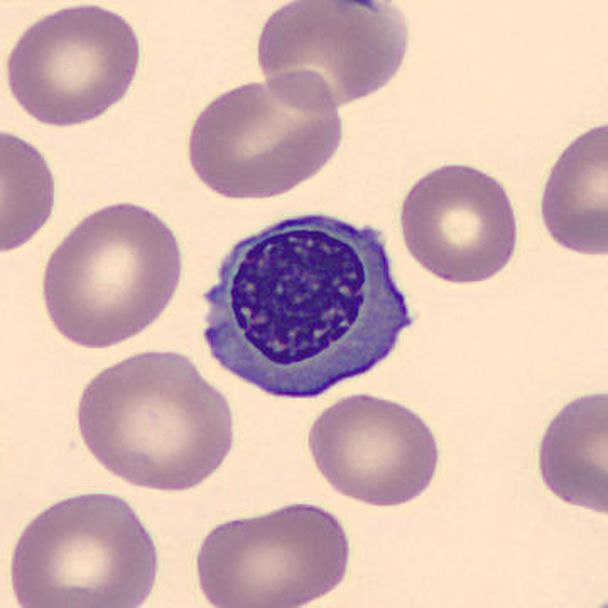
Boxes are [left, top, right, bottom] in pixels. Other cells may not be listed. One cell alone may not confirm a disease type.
Peripheral blood smear.
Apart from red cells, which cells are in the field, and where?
Erythroblast: [202, 209, 410, 398]